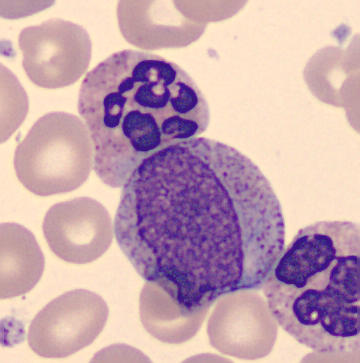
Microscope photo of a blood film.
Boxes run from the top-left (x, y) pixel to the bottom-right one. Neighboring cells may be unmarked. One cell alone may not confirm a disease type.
(112, 135) to (284, 319): myelocyte